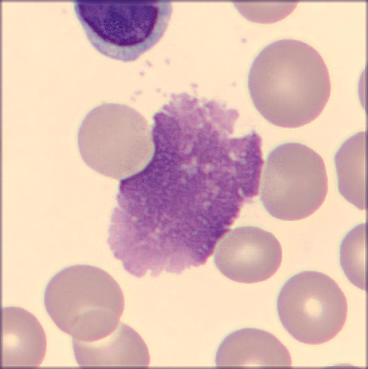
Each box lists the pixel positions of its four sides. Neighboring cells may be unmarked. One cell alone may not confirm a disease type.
Stained blood film.
left=106, top=97, right=260, bottom=276: lysed cell